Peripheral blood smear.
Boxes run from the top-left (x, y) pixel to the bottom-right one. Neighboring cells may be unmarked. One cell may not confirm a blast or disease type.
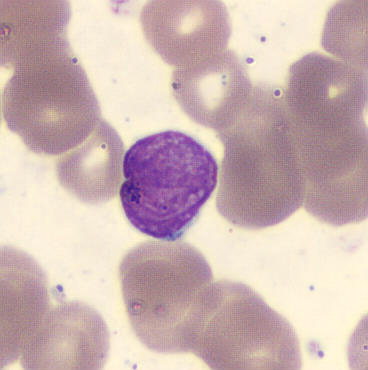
Sézary cell: (118, 126) to (219, 241)